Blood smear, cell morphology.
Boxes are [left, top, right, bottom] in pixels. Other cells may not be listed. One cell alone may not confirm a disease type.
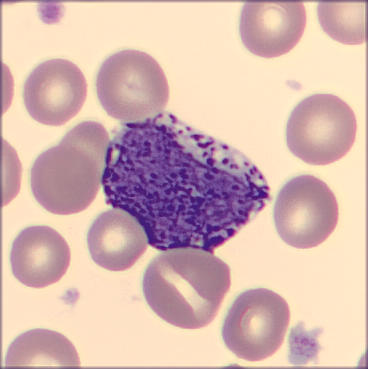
Basophil: [99, 106, 268, 255]